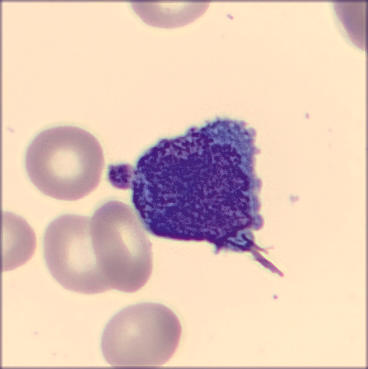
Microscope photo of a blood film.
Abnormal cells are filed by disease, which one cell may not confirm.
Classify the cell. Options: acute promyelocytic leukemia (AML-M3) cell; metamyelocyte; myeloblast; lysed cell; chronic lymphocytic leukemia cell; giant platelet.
This is an acute promyelocytic leukemia (AML-M3) cell.